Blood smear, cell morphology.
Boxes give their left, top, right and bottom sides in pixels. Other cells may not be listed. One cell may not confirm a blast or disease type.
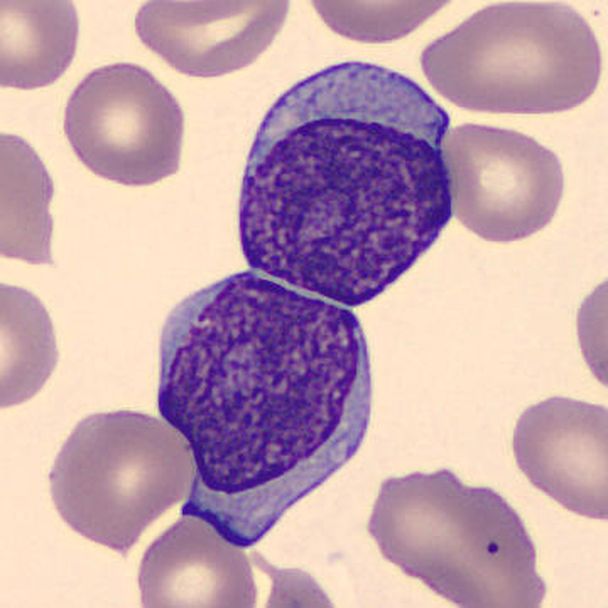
Myeloblast: left=151, top=268, right=376, bottom=546
Myeloblast: left=235, top=59, right=458, bottom=311